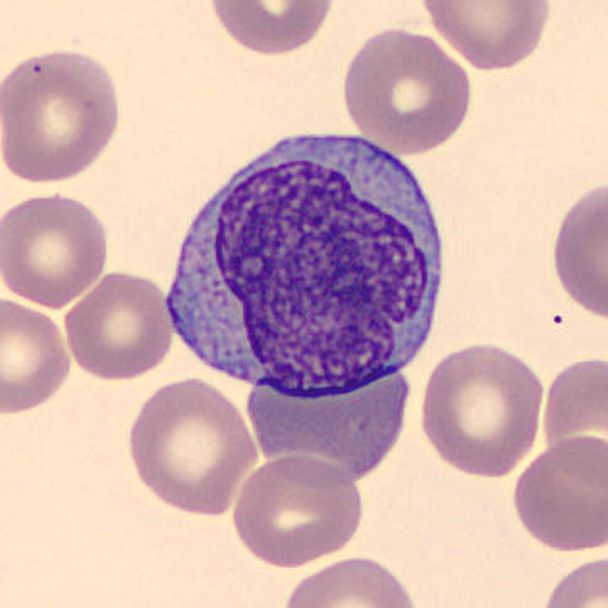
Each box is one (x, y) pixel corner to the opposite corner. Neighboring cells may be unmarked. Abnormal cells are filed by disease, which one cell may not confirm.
Blood smear, cell morphology.
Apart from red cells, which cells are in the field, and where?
Monoblast: (161, 129) to (446, 423)